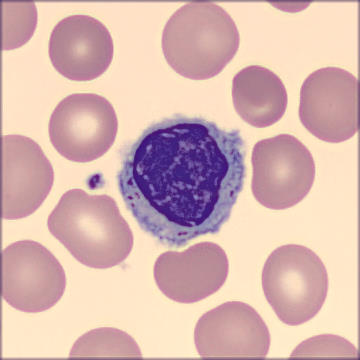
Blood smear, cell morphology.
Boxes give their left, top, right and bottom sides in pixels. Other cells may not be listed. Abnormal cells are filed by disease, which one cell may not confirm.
left=118, top=113, right=248, bottom=246: large granular lymphocyte